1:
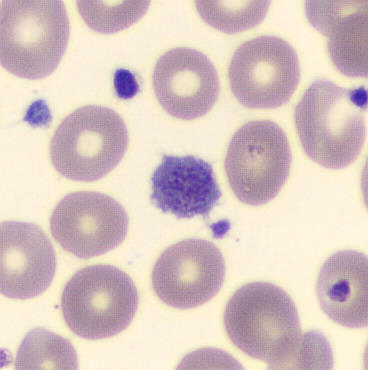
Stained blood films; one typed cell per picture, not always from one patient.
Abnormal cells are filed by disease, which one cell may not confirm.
Giant platelet.
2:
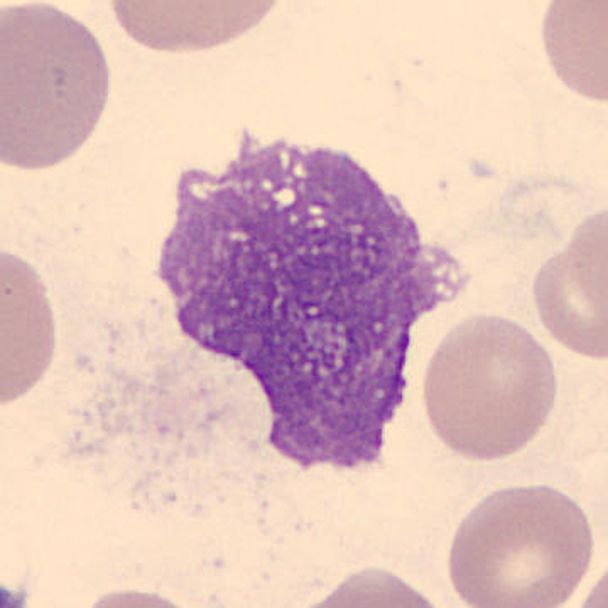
Lysed cell.
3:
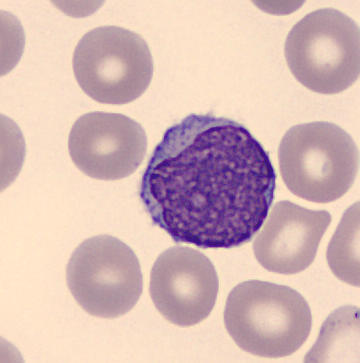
Mantle cell lymphoma cell.
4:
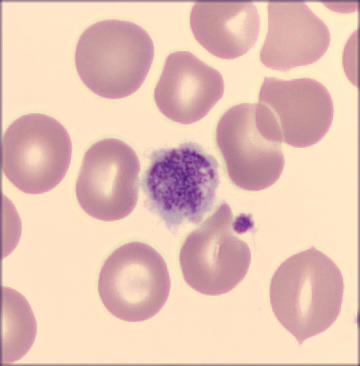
Giant platelet.